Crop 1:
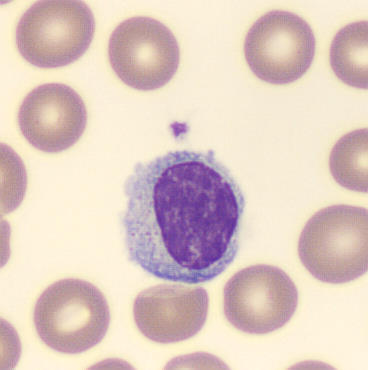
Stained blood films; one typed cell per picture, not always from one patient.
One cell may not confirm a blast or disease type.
Large granular lymphocyte.
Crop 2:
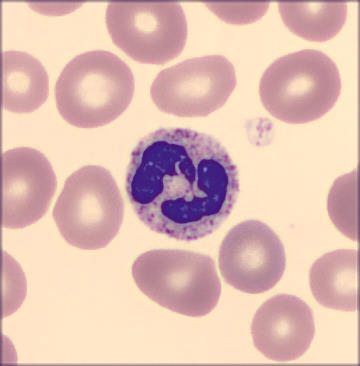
Neutrophil.
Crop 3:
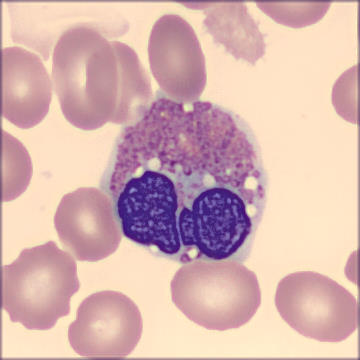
Eosinophil.
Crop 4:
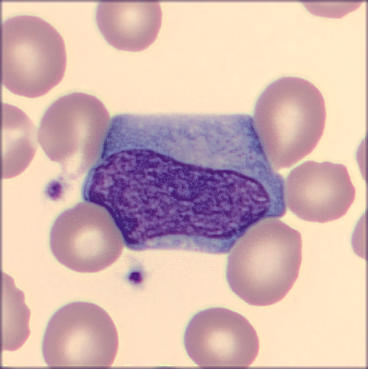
Hyperbasophilic/activated lymphocyte.